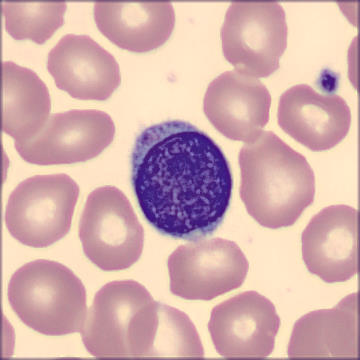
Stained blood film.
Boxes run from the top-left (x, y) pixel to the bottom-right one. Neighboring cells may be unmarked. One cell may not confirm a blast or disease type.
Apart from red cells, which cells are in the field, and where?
Lymphocyte: (129, 118) to (233, 240)